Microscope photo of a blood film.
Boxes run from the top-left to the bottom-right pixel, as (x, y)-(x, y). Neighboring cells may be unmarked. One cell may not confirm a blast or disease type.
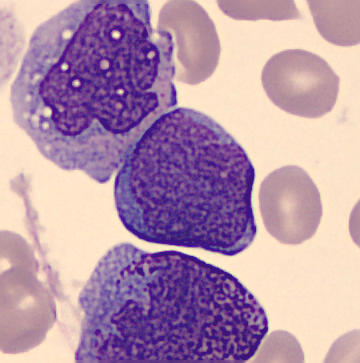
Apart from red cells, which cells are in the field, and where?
3 cells are marked: myeloblast (2) and monocyte (1).
Monocyte: (14, 0)-(144, 160)
Myeloblast: (69, 239)-(270, 362)
Myeloblast: (112, 107)-(258, 256)